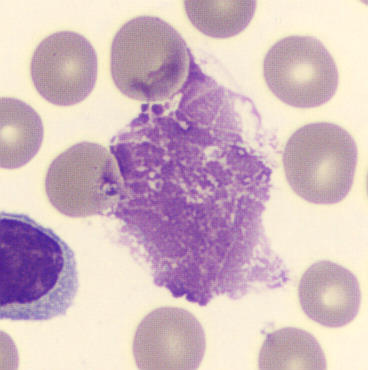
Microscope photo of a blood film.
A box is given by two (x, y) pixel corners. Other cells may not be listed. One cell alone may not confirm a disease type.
Lysed cell: (102, 65)-(278, 308)